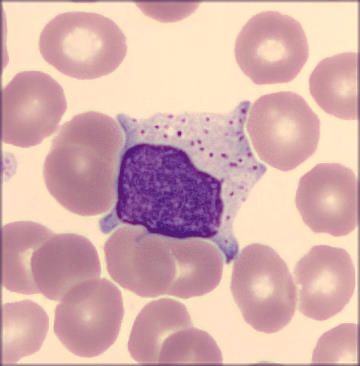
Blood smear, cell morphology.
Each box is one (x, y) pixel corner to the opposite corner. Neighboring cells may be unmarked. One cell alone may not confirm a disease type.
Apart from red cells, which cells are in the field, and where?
Large granular lymphocyte: (112, 110) to (263, 253)